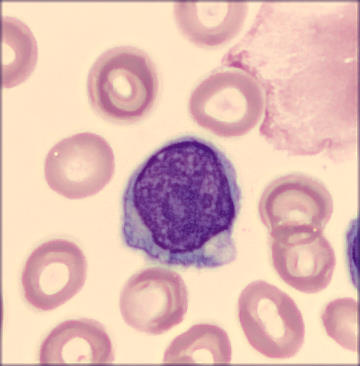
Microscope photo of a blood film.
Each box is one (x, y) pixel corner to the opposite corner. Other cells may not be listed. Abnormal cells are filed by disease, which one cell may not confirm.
Chronic lymphocytic leukemia cell: (119, 133) to (243, 273)
Chronic lymphocytic leukemia cell: (342, 201) to (358, 304)